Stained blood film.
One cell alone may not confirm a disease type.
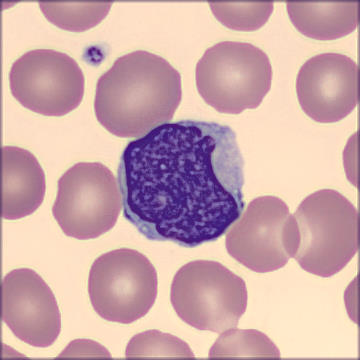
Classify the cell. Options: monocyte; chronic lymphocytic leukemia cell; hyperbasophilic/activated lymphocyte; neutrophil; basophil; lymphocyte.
This is a chronic lymphocytic leukemia cell.